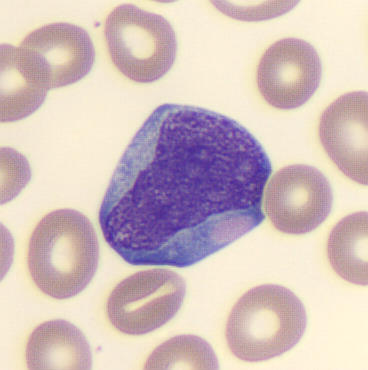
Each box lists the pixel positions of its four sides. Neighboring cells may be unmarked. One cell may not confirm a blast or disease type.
Peripheral blood smear.
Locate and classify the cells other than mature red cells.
Undifferentiated blast: left=94, top=99, right=277, bottom=277